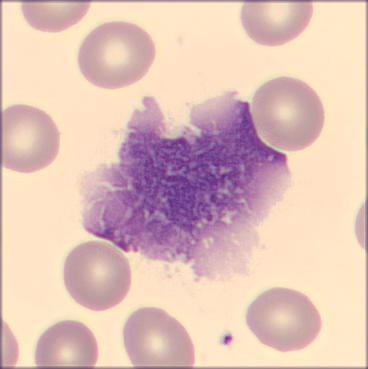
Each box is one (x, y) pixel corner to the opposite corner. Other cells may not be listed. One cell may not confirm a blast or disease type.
Peripheral blood smear.
(79, 96) to (291, 285): lysed cell